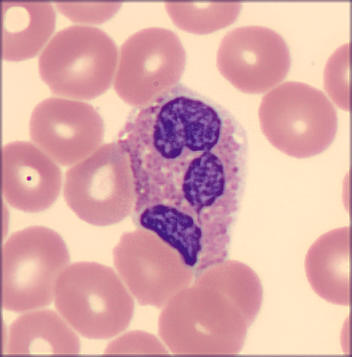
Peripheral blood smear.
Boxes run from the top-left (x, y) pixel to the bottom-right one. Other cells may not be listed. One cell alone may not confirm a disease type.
(118, 79) to (248, 300): eosinophil